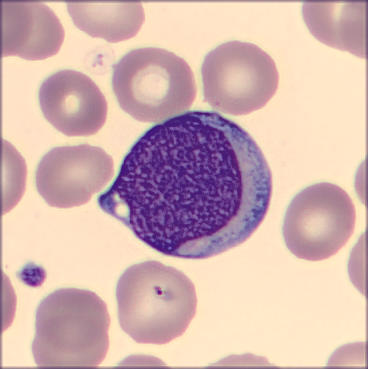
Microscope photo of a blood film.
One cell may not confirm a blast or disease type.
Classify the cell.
The cell is a myeloblast.